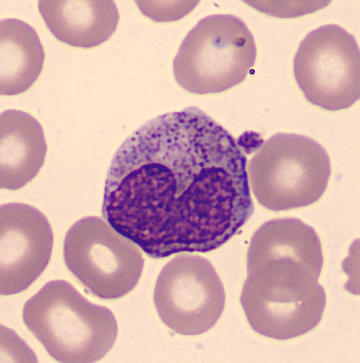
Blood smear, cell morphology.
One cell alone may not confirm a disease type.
Cell type: metamyelocyte.